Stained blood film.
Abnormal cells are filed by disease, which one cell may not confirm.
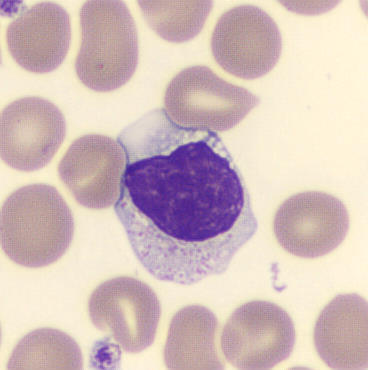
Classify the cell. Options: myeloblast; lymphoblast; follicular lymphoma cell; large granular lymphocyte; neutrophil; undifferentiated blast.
The cell is a large granular lymphocyte.